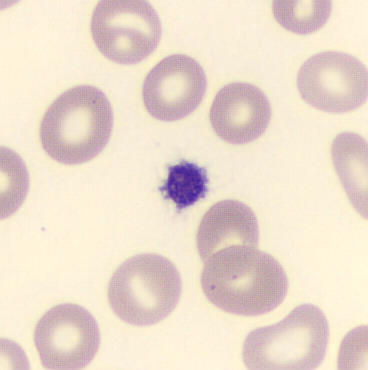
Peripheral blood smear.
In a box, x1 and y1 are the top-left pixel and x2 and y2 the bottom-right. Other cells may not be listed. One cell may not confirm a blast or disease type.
x1=148 y1=145 x2=228 y2=210: giant platelet